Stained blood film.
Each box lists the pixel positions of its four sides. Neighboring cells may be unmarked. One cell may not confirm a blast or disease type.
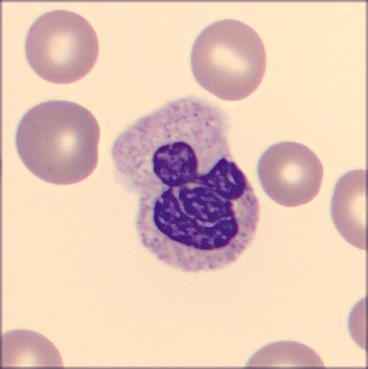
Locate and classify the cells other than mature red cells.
Neutrophil: left=111, top=99, right=258, bottom=274